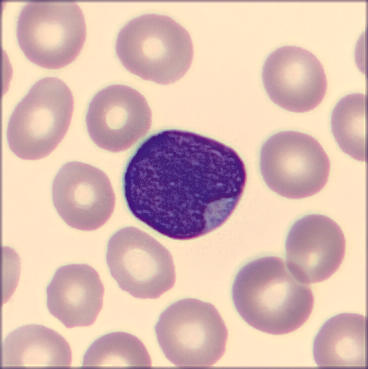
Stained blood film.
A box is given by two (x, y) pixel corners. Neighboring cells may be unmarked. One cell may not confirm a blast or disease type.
Lymphoblast: (122, 126)-(246, 241)